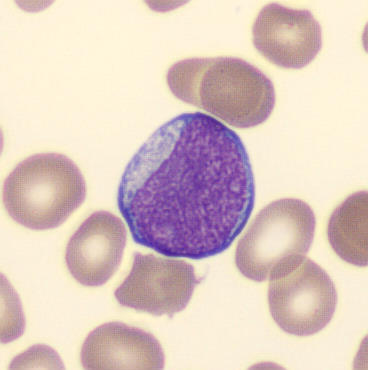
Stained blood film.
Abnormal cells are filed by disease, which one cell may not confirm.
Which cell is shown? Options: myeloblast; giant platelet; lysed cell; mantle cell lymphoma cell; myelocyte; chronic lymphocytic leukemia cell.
This is a myeloblast.